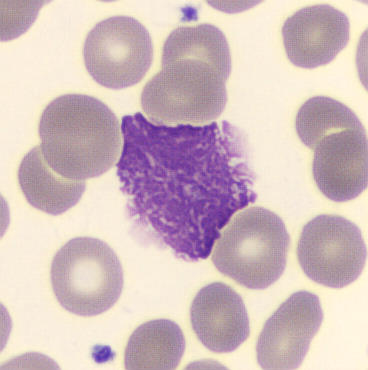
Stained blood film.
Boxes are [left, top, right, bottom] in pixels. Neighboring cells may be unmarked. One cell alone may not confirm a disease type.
[114, 113, 257, 264]: lysed cell